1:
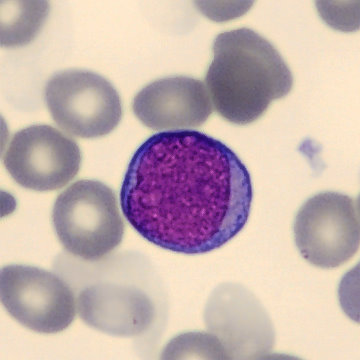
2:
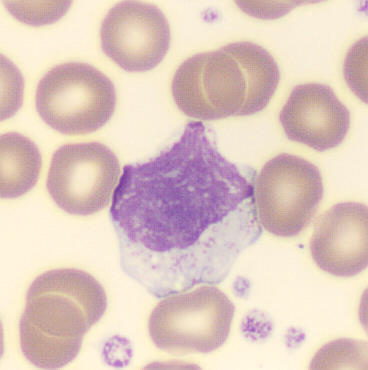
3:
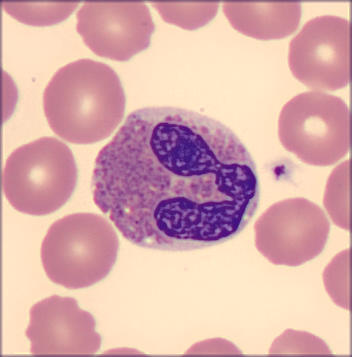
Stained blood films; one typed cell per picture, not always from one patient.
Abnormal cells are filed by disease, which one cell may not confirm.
1: undifferentiated blast
2: large granular lymphocyte
3: eosinophil